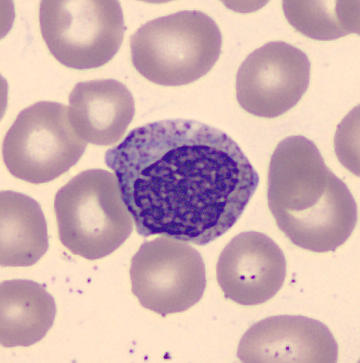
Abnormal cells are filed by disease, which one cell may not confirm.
Peripheral blood smear.
The cell is a myelocyte.